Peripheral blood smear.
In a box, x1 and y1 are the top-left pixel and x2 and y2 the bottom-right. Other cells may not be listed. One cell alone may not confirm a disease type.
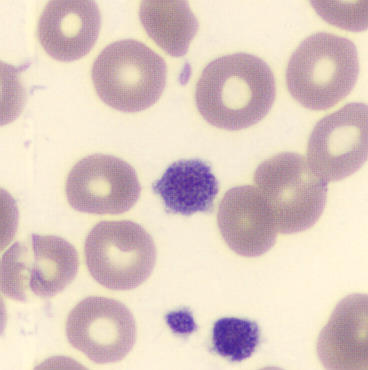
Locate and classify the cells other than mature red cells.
Giant platelet: x1=153 y1=155 x2=220 y2=218
Giant platelet: x1=208 y1=314 x2=261 y2=362